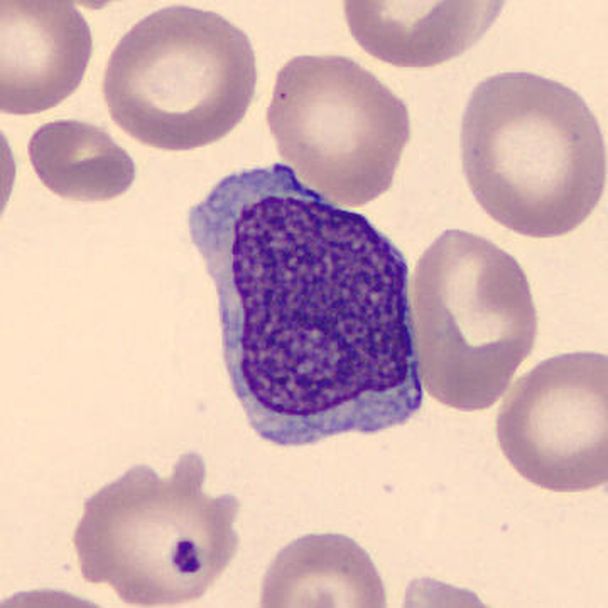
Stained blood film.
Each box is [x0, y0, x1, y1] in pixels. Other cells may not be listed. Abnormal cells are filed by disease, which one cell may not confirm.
[189, 164, 427, 448]: myeloblast